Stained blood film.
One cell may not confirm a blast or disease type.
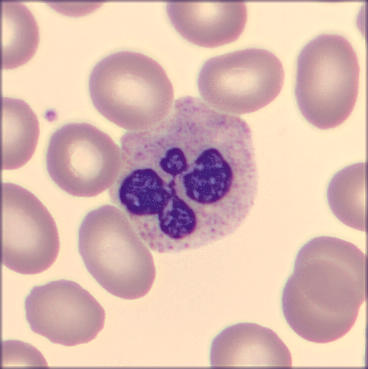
The cell is a neutrophil.